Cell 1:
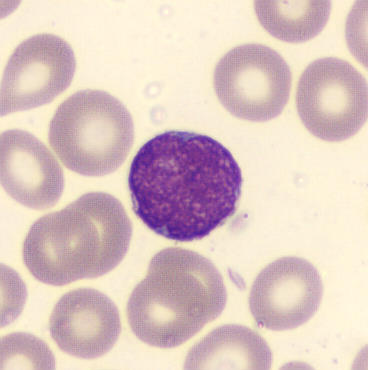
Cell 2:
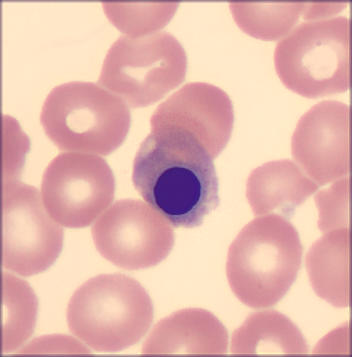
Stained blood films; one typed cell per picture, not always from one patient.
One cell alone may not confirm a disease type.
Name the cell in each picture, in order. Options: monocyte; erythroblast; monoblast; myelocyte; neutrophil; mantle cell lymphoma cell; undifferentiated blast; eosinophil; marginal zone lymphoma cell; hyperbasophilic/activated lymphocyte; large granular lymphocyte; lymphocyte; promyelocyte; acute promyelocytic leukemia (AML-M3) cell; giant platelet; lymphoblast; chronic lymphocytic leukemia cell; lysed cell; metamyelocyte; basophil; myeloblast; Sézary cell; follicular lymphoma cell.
Cell 1: mantle cell lymphoma cell
Cell 2: erythroblast